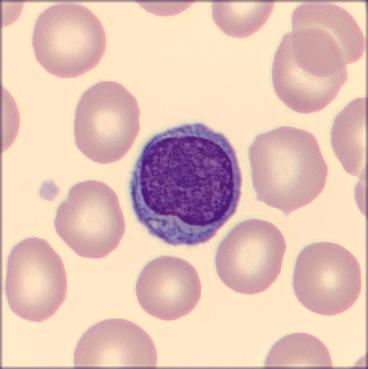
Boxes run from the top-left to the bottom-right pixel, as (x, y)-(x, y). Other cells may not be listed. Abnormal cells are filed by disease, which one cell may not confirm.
Peripheral blood smear.
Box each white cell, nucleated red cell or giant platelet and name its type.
Lymphocyte: (128, 120)-(242, 247)